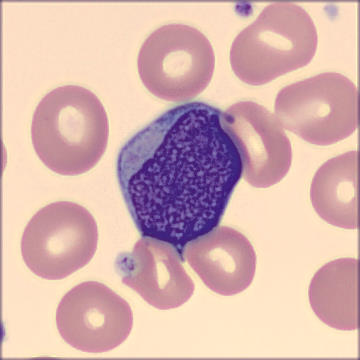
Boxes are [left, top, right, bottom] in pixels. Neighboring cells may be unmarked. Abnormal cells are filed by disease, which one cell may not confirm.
Stained blood film.
Undifferentiated blast: [115, 99, 245, 247]